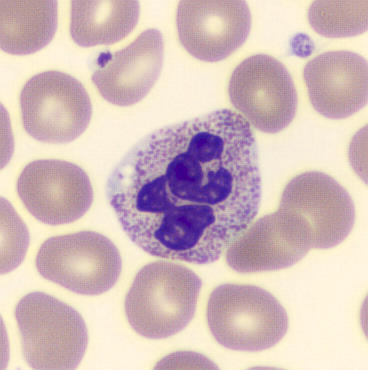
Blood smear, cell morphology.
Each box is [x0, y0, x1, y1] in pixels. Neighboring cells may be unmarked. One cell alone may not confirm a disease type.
Neutrophil: [104, 108, 264, 267]